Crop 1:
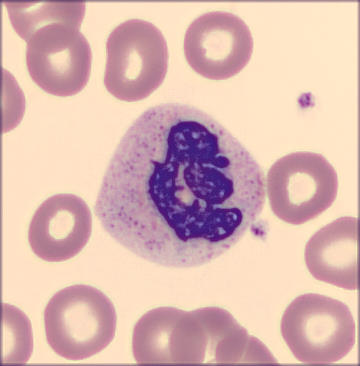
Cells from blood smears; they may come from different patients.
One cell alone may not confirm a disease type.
Neutrophil.
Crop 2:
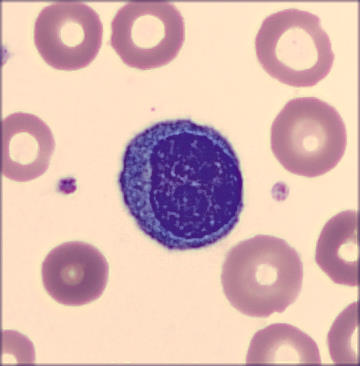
Hyperbasophilic/activated lymphocyte.
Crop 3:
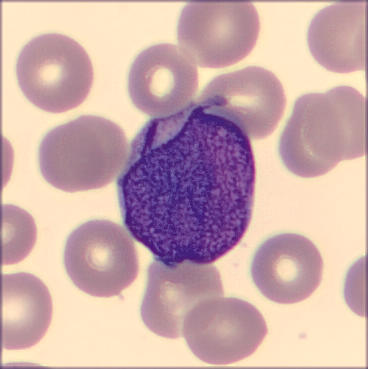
Myeloblast.
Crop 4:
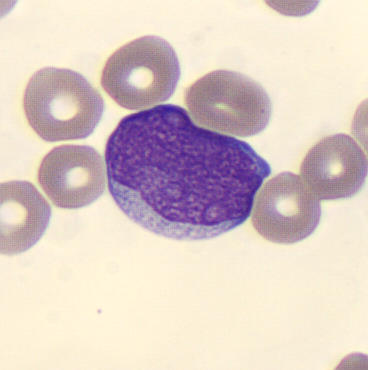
Myeloblast.